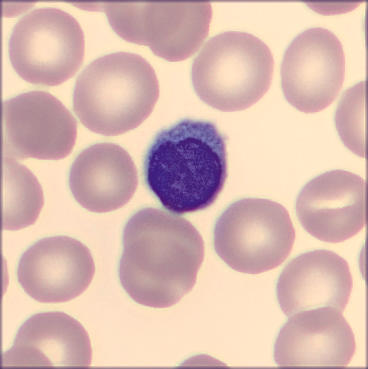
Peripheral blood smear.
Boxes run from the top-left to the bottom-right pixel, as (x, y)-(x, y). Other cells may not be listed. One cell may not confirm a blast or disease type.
Lymphocyte: (142, 116)-(229, 213)